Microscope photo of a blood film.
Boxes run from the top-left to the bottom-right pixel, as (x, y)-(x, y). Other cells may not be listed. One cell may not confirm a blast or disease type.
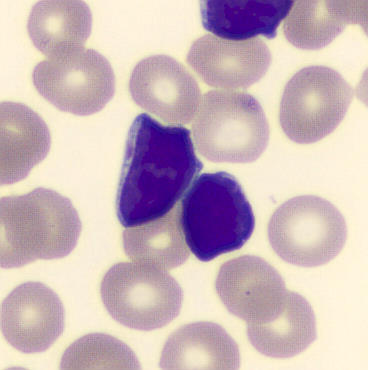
Chronic lymphocytic leukemia cell: (114, 108)-(202, 227)
Chronic lymphocytic leukemia cell: (177, 168)-(257, 261)